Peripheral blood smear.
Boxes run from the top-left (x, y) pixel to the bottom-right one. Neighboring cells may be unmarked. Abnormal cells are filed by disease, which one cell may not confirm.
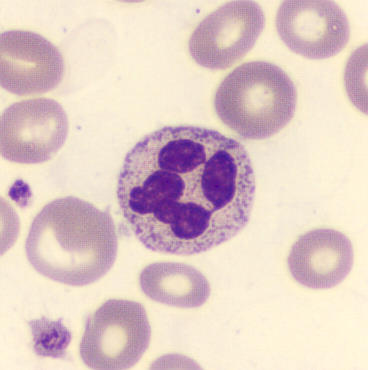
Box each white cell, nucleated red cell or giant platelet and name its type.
Neutrophil: (115, 121) to (259, 259)